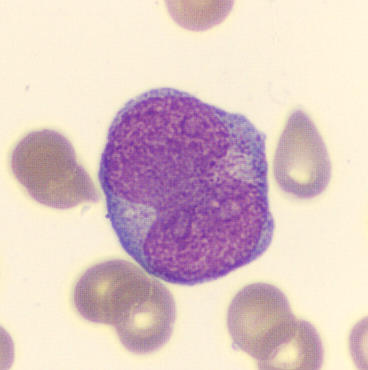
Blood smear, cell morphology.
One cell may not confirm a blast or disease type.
Acute promyelocytic leukemia (AML-M3) cell.